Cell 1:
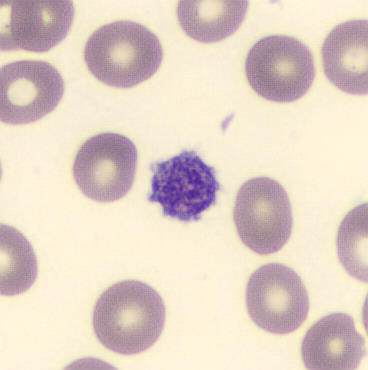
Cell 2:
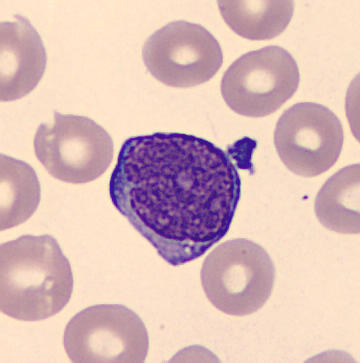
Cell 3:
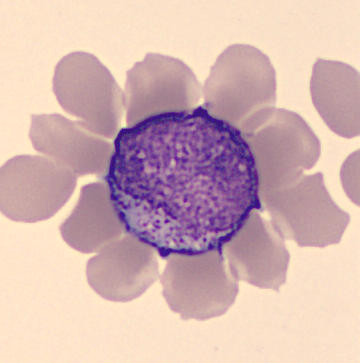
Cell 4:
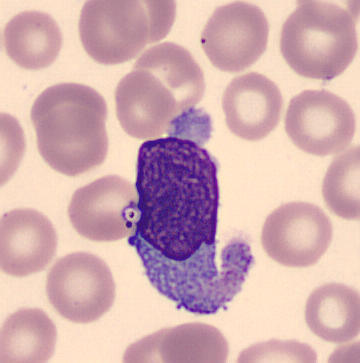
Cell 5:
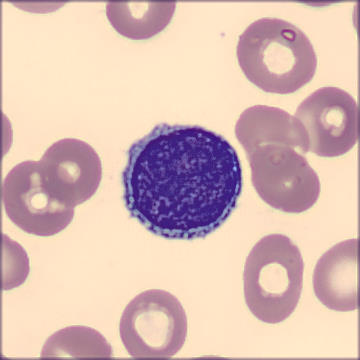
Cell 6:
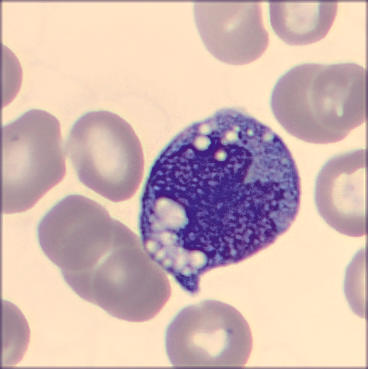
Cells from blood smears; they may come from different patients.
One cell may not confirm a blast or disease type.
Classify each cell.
Cell 1: giant platelet
Cell 2: lymphoblast
Cell 3: myelocyte
Cell 4: hyperbasophilic/activated lymphocyte
Cell 5: mantle cell lymphoma cell
Cell 6: monocyte